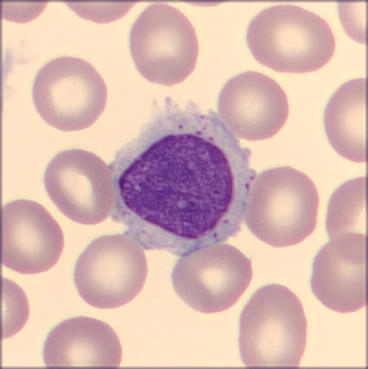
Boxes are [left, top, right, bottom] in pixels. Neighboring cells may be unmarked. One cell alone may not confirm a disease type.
Stained blood film.
[106, 103, 252, 256]: large granular lymphocyte